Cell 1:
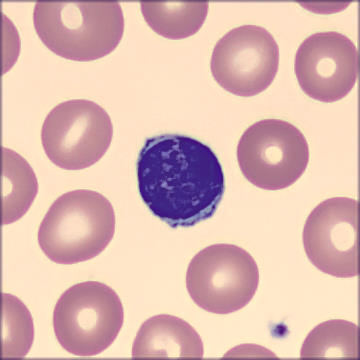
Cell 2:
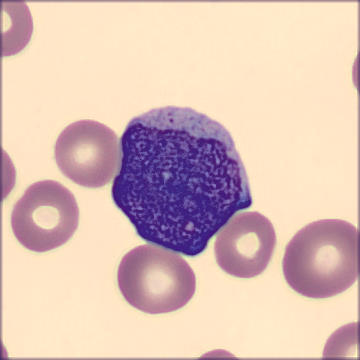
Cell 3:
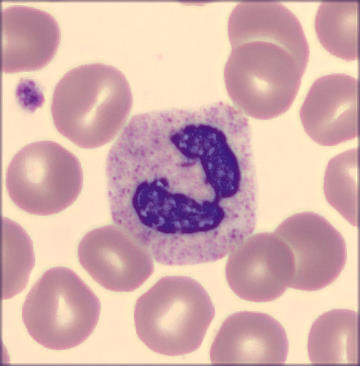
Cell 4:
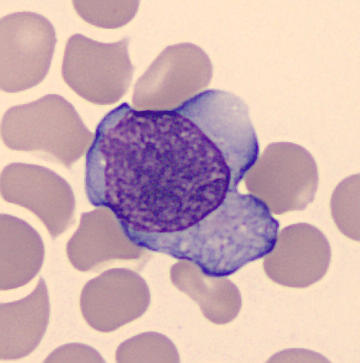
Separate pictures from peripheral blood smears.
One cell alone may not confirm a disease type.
Cell 1: chronic lymphocytic leukemia cell
Cell 2: acute promyelocytic leukemia (AML-M3) cell
Cell 3: neutrophil
Cell 4: hyperbasophilic/activated lymphocyte